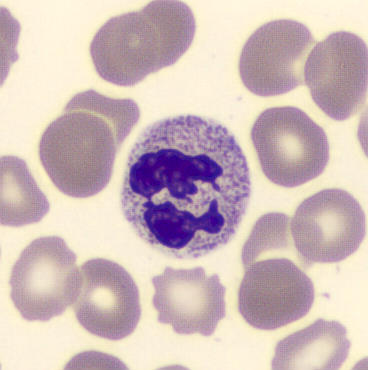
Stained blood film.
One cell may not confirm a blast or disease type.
This is a neutrophil.